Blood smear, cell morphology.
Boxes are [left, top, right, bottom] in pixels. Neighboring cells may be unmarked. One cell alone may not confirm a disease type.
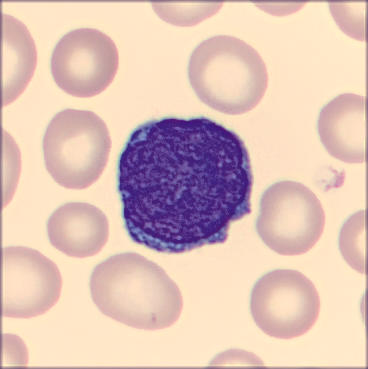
Sézary cell: [114, 111, 253, 256]